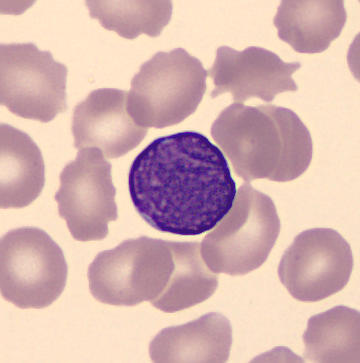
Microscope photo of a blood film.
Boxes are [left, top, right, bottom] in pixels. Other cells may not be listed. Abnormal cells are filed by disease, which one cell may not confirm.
[127, 131, 236, 238]: follicular lymphoma cell